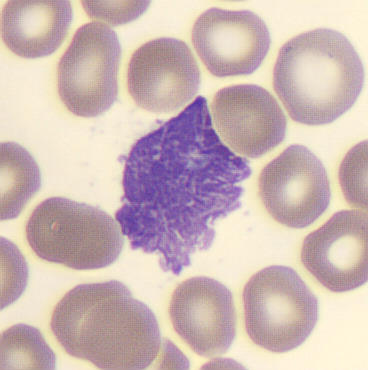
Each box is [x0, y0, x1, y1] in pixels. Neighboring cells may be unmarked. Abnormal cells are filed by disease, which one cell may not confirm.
Blood smear, cell morphology.
[113, 94, 253, 278]: lysed cell